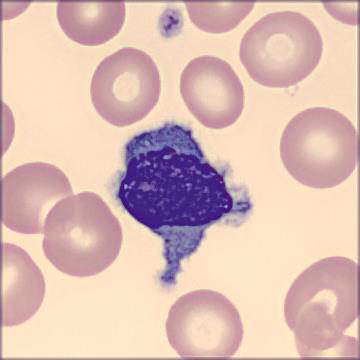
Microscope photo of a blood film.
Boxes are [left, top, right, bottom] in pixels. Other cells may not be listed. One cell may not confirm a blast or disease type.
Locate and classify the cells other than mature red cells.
Large granular lymphocyte: [113, 119, 234, 284]